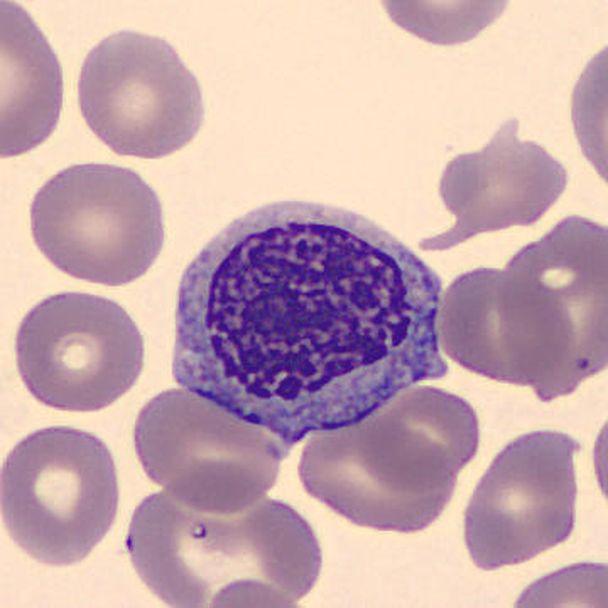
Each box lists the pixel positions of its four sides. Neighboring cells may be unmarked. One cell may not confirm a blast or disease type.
Stained blood film.
left=135, top=185, right=443, bottom=449: myelocyte